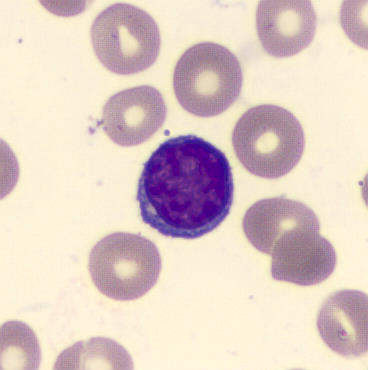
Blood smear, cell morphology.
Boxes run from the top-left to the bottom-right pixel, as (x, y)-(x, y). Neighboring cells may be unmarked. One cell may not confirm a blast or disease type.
Lymphocyte: (134, 133)-(236, 241)